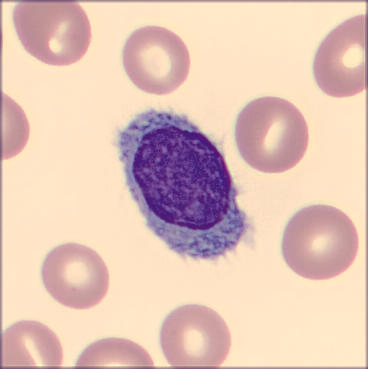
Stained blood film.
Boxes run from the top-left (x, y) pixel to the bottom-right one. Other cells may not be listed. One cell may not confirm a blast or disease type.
(116, 104) to (246, 263): marginal zone lymphoma cell